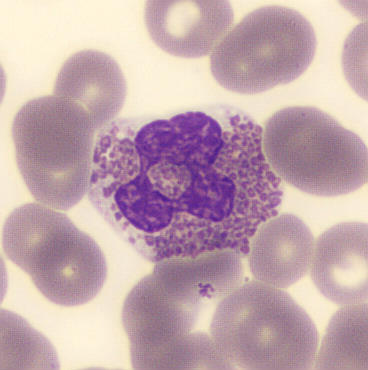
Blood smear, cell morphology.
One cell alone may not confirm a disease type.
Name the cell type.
The cell is an eosinophil.